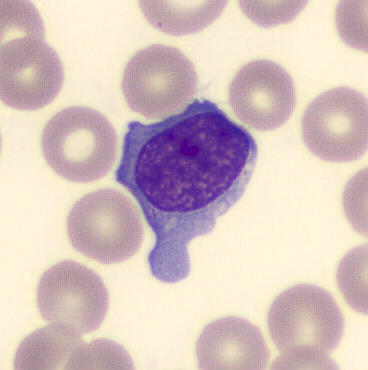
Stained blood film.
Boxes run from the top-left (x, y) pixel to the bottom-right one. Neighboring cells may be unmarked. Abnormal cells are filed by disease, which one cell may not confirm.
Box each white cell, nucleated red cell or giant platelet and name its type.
Hyperbasophilic/activated lymphocyte: (117, 94) to (259, 279)